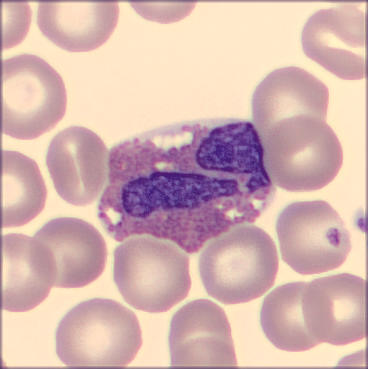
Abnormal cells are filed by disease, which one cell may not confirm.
Stained blood film.
Classified as an eosinophil.